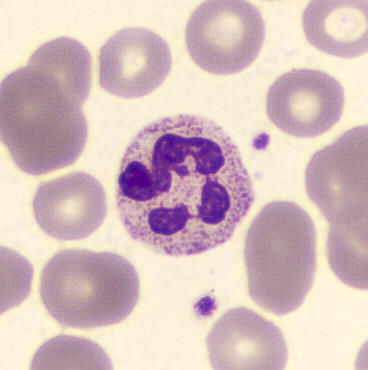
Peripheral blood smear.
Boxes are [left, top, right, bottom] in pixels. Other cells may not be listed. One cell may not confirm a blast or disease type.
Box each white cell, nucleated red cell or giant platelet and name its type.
Neutrophil: [114, 110, 255, 258]